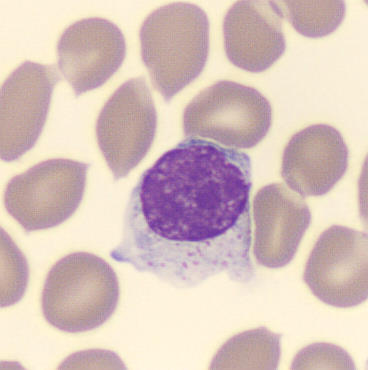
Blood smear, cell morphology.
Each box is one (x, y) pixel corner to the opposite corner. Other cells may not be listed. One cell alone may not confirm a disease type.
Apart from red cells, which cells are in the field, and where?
Large granular lymphocyte: (111, 136) to (258, 290)